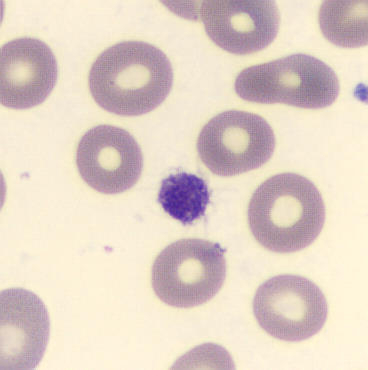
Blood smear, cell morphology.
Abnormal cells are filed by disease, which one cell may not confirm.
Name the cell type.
Giant platelet.